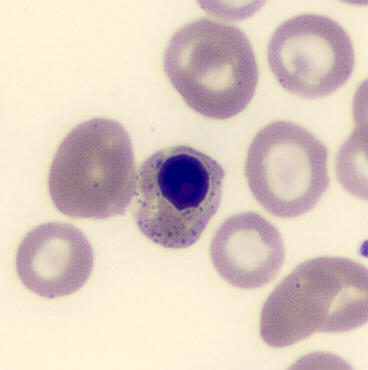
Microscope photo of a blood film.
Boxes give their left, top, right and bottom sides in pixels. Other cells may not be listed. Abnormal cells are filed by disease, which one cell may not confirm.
left=134, top=141, right=224, bottom=250: erythroblast